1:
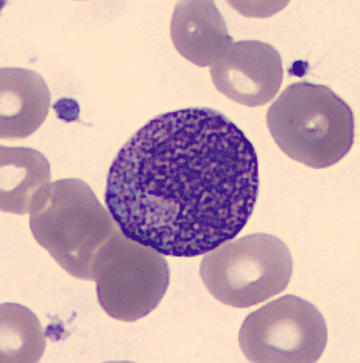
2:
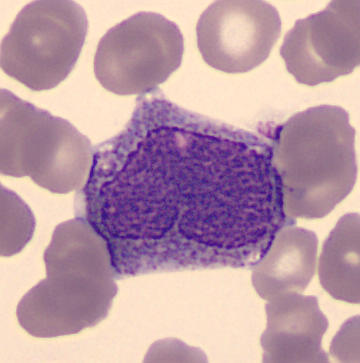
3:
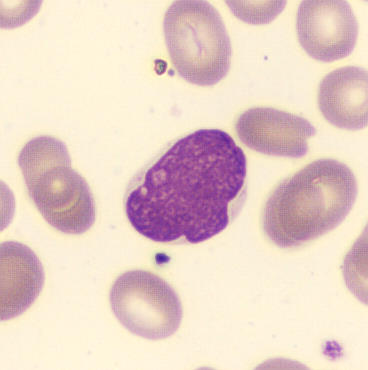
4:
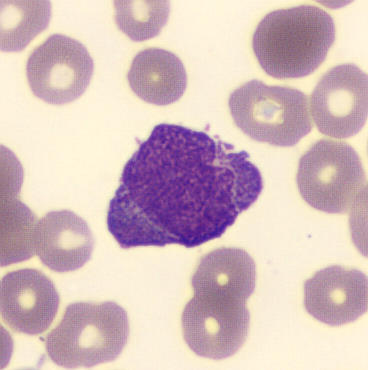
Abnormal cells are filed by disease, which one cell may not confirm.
Separate pictures from peripheral blood smears.
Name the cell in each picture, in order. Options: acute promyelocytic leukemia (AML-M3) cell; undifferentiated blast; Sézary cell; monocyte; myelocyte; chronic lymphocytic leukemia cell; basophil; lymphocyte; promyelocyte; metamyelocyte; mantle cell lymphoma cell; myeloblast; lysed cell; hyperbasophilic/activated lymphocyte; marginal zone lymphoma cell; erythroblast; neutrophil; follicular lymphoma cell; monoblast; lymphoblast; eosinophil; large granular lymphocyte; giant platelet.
1: promyelocyte
2: promyelocyte
3: lymphoblast
4: acute promyelocytic leukemia (AML-M3) cell